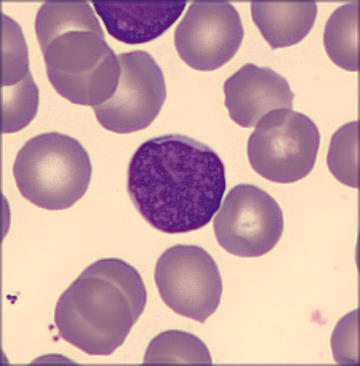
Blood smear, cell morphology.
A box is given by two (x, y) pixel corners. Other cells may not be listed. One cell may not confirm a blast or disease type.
Follicular lymphoma cell: (125, 133)-(225, 234)